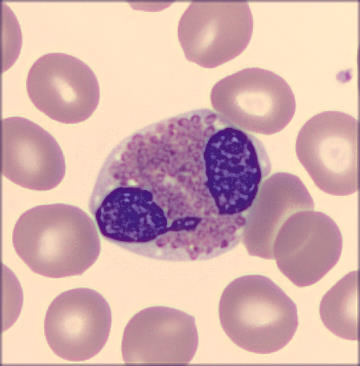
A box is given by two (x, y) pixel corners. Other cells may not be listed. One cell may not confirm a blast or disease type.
Stained blood film.
(88, 106)-(265, 264): eosinophil